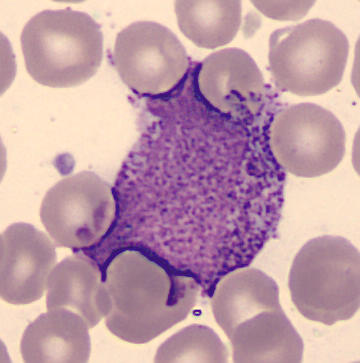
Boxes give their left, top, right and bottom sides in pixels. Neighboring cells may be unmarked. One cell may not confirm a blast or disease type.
Microscope photo of a blood film.
left=77, top=50, right=251, bottom=319: promyelocyte